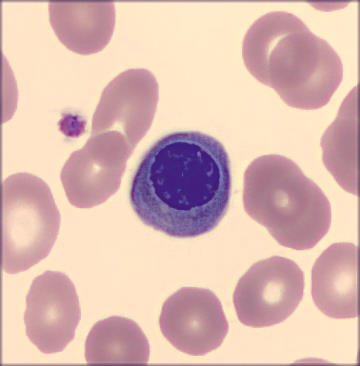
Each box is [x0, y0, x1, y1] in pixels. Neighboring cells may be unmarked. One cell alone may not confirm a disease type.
Peripheral blood smear.
Erythroblast: [129, 128, 233, 238]